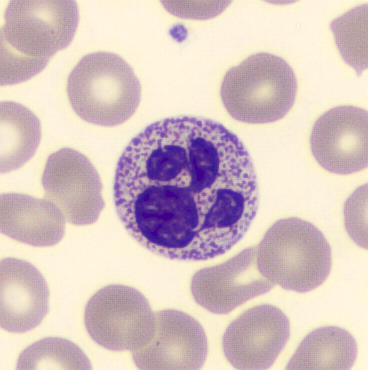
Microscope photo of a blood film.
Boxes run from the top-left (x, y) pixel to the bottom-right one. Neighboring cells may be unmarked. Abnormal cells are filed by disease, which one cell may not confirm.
Neutrophil: (110, 113) to (262, 265)